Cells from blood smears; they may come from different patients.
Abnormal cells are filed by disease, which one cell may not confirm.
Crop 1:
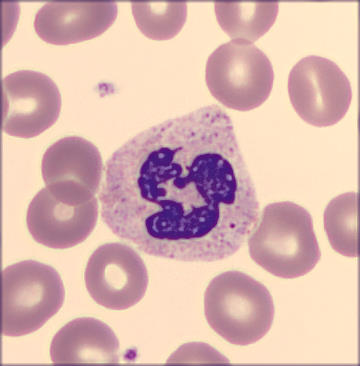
Neutrophil.
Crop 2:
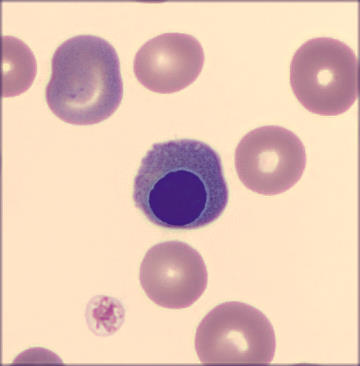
Erythroblast.